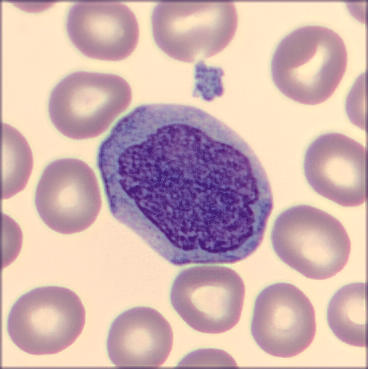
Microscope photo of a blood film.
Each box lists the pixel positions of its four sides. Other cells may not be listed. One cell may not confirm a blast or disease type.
Monoblast: left=94, top=102, right=274, bottom=268